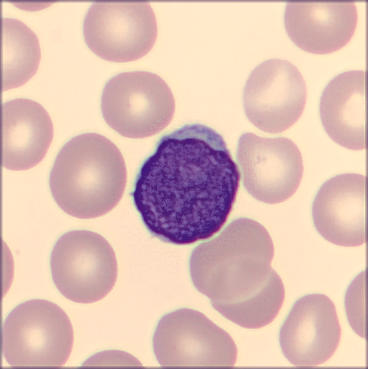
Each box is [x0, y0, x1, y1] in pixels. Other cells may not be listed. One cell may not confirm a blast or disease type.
Microscope photo of a blood film.
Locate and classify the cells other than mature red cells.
Sézary cell: [131, 122, 240, 246]